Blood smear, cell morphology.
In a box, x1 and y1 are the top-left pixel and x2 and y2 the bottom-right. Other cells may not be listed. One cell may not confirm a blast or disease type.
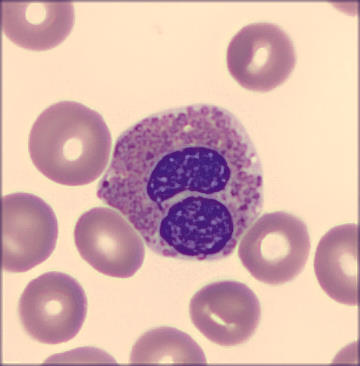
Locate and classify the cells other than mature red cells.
Eosinophil: x1=98 y1=101 x2=265 y2=263